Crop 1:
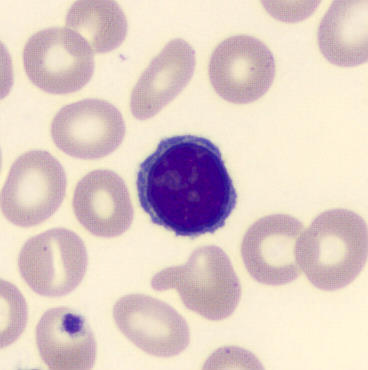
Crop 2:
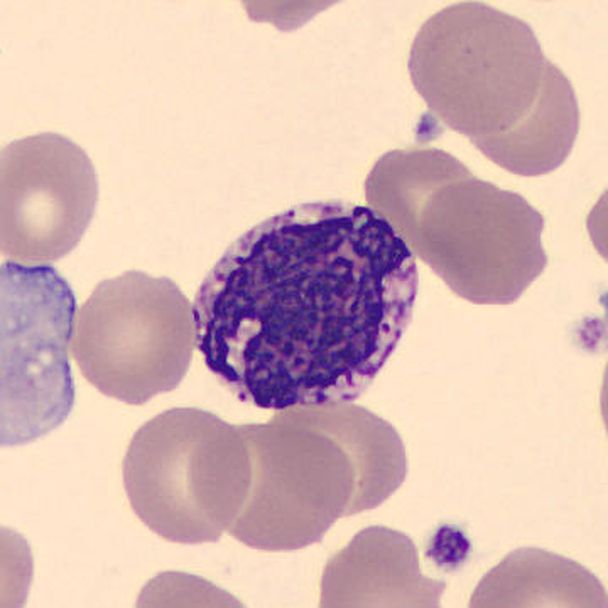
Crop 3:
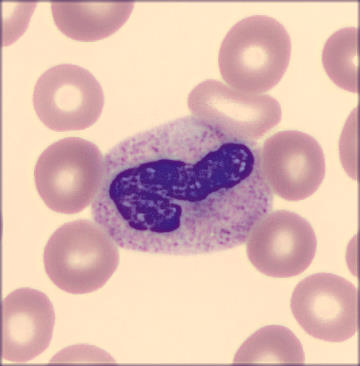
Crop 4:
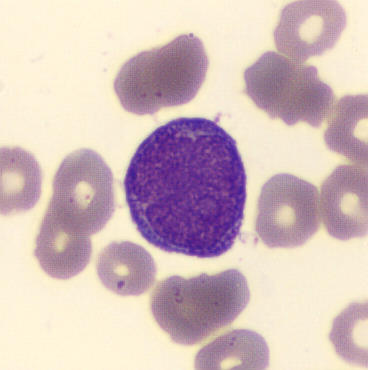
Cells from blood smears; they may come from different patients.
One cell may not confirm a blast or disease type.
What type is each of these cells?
Crop 1: lymphocyte
Crop 2: basophil
Crop 3: neutrophil
Crop 4: acute promyelocytic leukemia (AML-M3) cell